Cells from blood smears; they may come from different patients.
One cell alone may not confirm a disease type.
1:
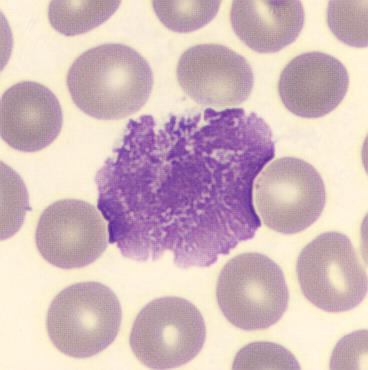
Lysed cell.
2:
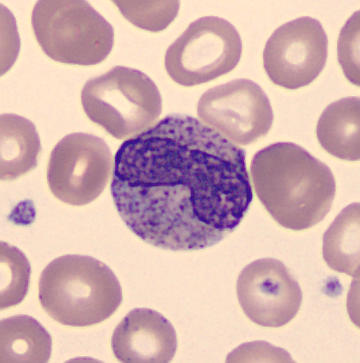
Metamyelocyte.
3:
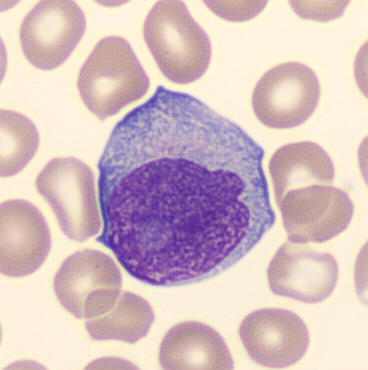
Monoblast.
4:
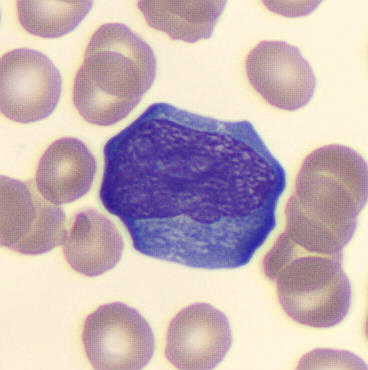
Hyperbasophilic/activated lymphocyte.
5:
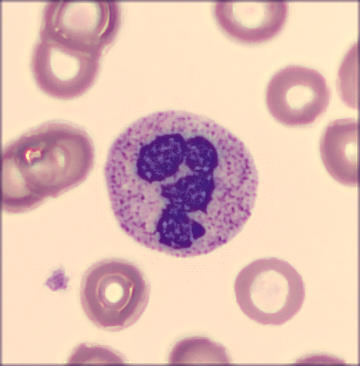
Neutrophil.
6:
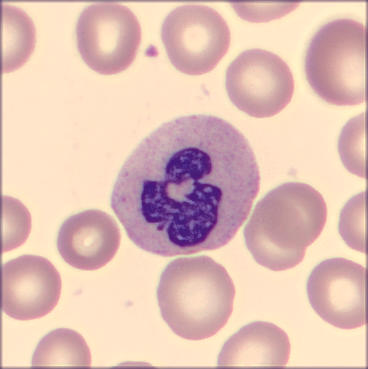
Neutrophil.